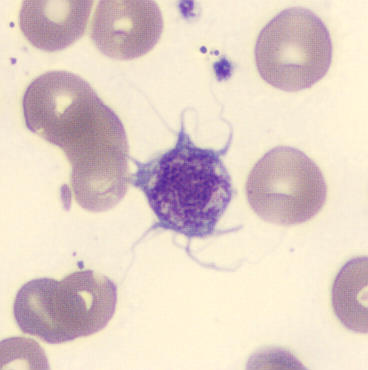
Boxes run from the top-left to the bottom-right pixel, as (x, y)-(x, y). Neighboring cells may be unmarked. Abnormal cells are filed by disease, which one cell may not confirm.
Blood smear, cell morphology.
(136, 131)-(235, 240): giant platelet